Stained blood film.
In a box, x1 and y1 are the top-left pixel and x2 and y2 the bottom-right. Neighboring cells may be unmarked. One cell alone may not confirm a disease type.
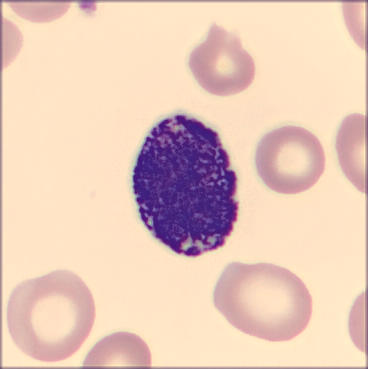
Basophil: x1=128 y1=109 x2=240 y2=256